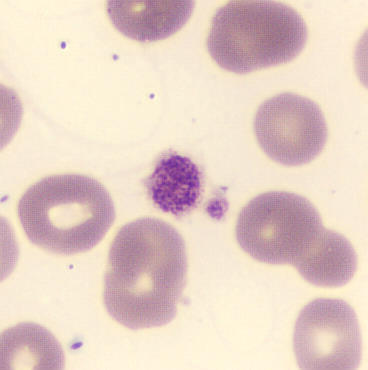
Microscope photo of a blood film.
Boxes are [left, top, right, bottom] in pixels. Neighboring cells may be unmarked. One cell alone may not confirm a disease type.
Giant platelet: [127, 145, 212, 217]